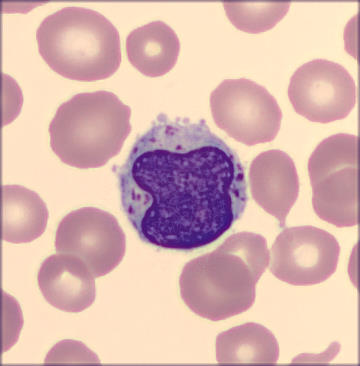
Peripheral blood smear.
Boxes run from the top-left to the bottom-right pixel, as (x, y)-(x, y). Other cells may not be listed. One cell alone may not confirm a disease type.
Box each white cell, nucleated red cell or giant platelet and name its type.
Large granular lymphocyte: (118, 116)-(248, 254)